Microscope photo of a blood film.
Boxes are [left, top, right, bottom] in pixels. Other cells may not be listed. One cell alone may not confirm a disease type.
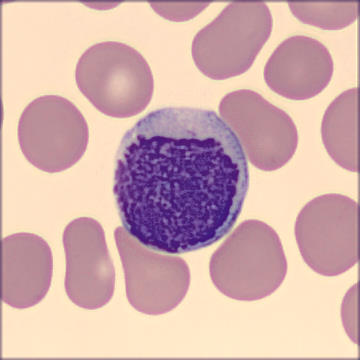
Chronic lymphocytic leukemia cell: [112, 104, 249, 254]